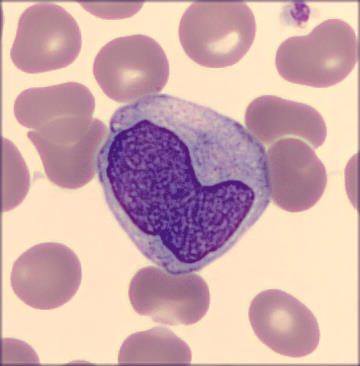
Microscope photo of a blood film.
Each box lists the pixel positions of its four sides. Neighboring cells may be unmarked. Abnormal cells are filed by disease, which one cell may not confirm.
Monocyte: left=94, top=92, right=271, bottom=276